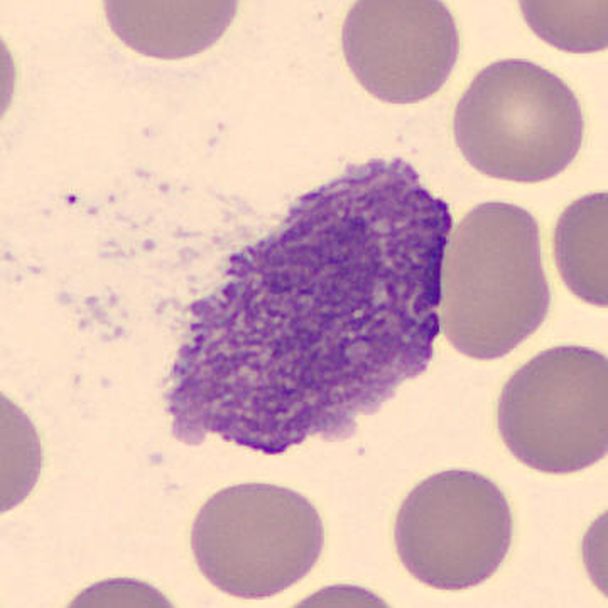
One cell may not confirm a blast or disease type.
Peripheral blood smear.
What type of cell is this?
The cell is a lysed cell.